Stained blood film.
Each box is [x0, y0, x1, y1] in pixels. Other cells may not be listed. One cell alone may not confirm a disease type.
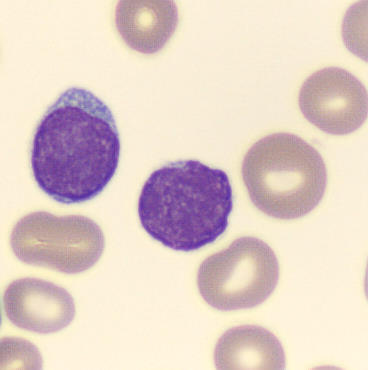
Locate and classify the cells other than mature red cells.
Follicular lymphoma cell: [28, 84, 123, 205]
Follicular lymphoma cell: [135, 155, 235, 253]